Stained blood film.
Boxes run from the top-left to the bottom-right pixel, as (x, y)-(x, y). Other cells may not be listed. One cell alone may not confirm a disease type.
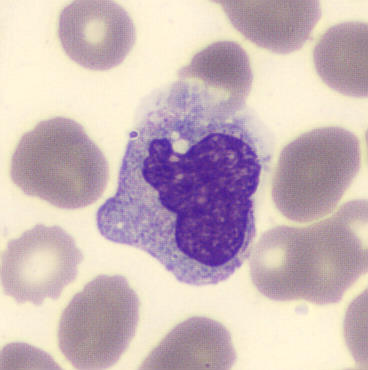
(95, 81)-(265, 292): monocyte